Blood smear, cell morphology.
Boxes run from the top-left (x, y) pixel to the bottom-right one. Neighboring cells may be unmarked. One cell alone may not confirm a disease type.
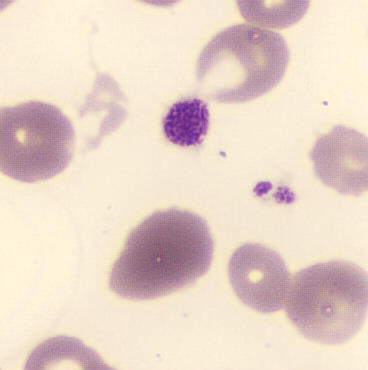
(151, 87) to (216, 166): giant platelet